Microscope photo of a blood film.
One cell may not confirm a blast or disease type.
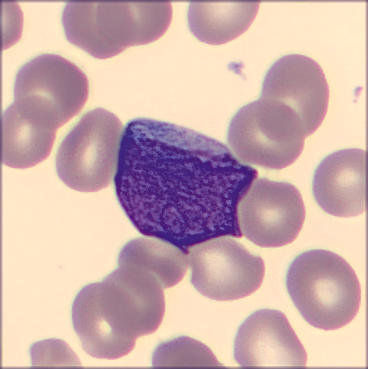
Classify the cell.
This is a myeloblast.